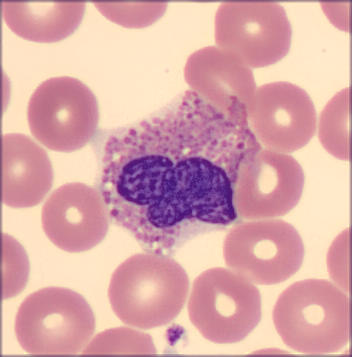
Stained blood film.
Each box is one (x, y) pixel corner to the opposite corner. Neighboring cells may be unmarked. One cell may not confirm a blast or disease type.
Eosinophil: (98, 88) to (258, 251)